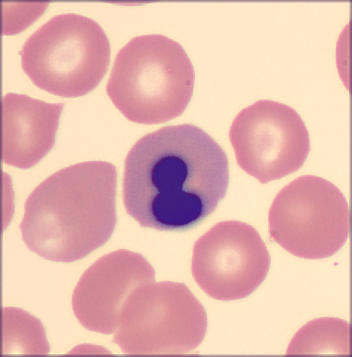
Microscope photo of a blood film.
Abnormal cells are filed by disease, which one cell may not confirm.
Cell type: erythroblast.